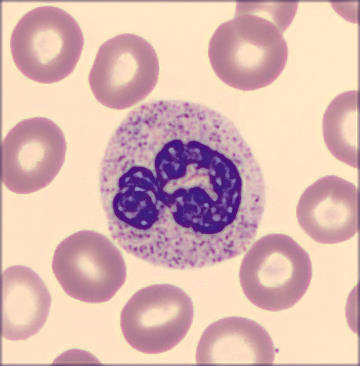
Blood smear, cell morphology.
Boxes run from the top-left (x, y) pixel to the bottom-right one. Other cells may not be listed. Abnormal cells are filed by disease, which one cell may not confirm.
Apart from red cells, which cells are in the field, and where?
Neutrophil: (96, 97) to (266, 272)